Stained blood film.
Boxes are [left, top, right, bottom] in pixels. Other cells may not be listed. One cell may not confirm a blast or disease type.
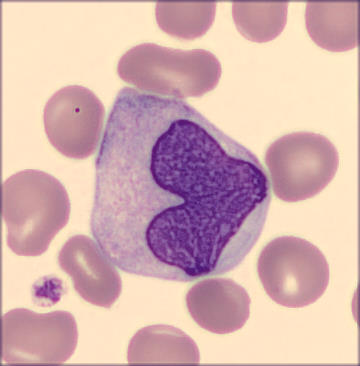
Monocyte: [88, 85, 266, 286]